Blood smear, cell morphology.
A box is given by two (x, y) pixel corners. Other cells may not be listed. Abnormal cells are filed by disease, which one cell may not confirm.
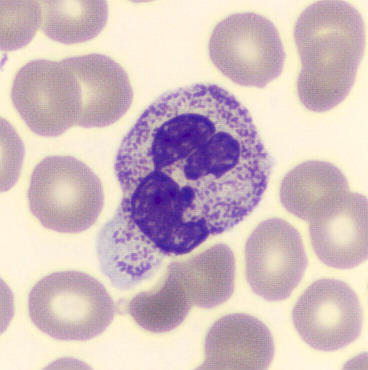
(110, 81)-(275, 258): neutrophil